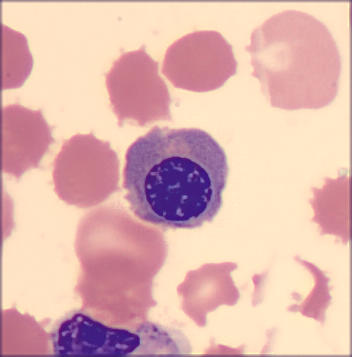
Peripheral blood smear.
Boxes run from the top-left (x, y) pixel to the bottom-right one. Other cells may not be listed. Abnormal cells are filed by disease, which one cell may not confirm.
(123, 125) to (230, 232): erythroblast